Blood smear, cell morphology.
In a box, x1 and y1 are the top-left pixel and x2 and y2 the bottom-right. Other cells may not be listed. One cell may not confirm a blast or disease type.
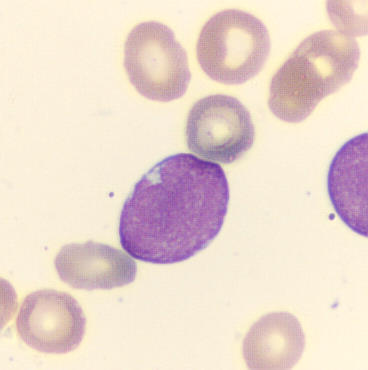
Lymphoblast: x1=116 y1=149 x2=233 y2=267